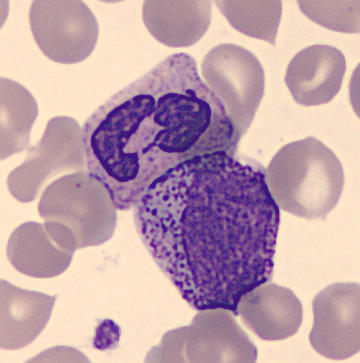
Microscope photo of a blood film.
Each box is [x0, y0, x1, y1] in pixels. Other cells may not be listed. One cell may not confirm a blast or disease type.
[126, 139, 301, 363]: promyelocyte